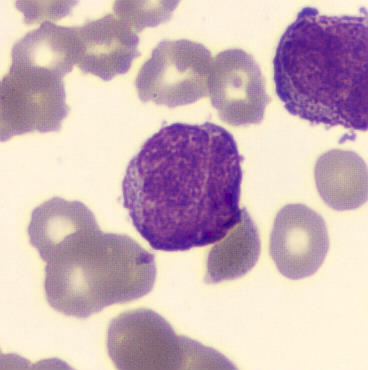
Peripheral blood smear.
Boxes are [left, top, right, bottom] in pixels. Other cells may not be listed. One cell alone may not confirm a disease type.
Acute promyelocytic leukemia (AML-M3) cell: [120, 119, 246, 251]
Acute promyelocytic leukemia (AML-M3) cell: [270, 3, 368, 133]